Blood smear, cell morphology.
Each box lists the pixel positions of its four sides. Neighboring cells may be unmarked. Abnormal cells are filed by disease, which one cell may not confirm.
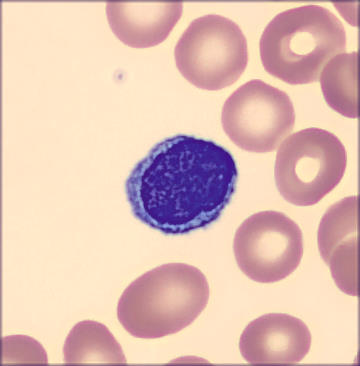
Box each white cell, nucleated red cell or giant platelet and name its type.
Lymphocyte: left=124, top=132, right=238, bottom=237